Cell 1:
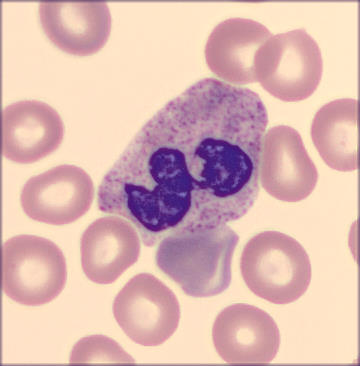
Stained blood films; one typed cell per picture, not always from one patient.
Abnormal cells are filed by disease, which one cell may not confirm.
Neutrophil.
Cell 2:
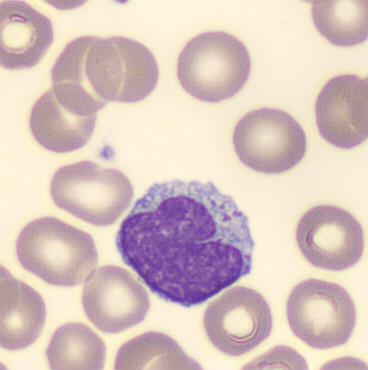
Large granular lymphocyte.
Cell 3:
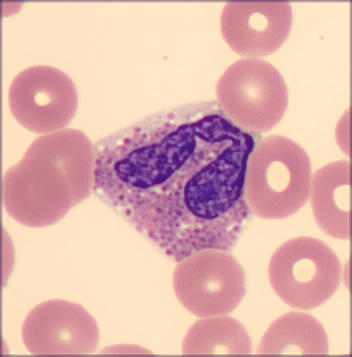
Eosinophil.
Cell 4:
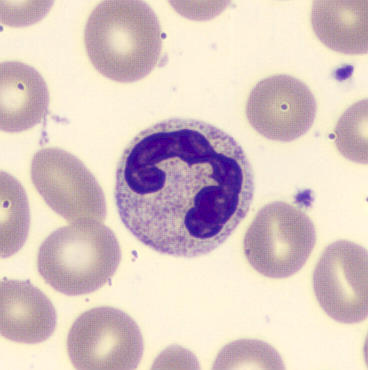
Neutrophil.